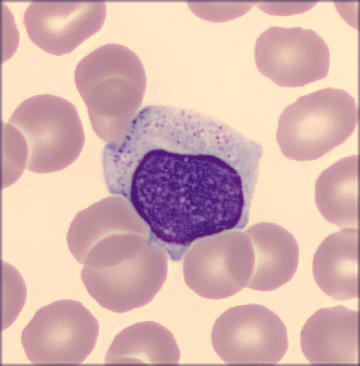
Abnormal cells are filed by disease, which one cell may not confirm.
Blood smear, cell morphology.
Large granular lymphocyte.